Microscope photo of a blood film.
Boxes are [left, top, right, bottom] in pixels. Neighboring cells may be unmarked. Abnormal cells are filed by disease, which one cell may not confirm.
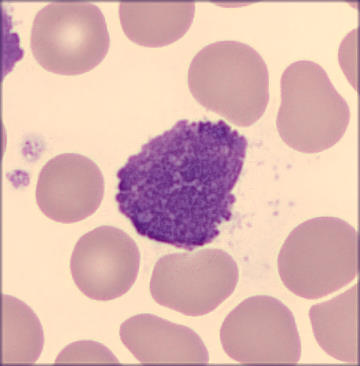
[113, 117, 248, 251]: lysed cell